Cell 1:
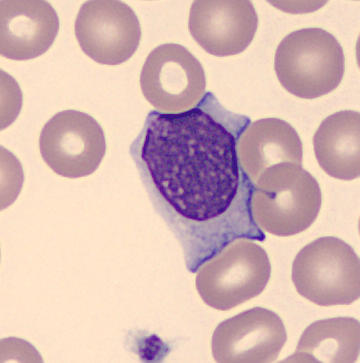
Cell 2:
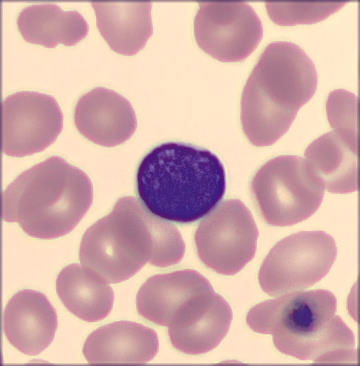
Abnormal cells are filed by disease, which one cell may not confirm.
Stained blood films; one typed cell per picture, not always from one patient.
Cell 1: hyperbasophilic/activated lymphocyte
Cell 2: lymphoblast